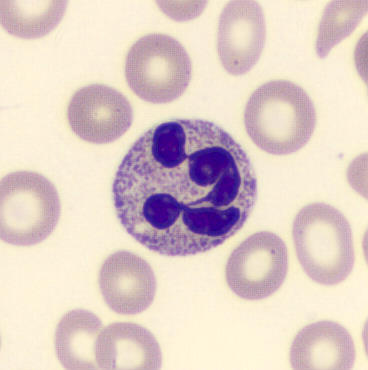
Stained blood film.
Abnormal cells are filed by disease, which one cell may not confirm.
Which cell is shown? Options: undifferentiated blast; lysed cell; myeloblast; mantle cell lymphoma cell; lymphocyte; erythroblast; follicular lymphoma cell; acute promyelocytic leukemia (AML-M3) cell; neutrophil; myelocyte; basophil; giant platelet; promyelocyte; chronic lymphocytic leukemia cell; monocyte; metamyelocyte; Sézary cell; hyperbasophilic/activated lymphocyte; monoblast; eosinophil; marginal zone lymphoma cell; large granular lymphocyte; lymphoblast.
Neutrophil.